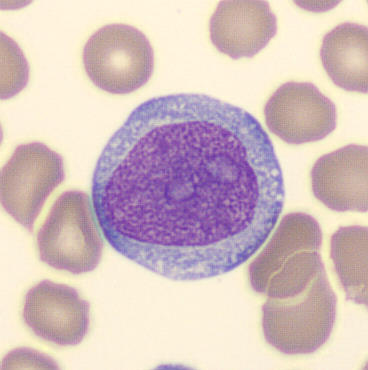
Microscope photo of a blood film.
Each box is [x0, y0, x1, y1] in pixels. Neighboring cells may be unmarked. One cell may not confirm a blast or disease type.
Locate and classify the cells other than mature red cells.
Monoblast: [89, 86, 287, 285]